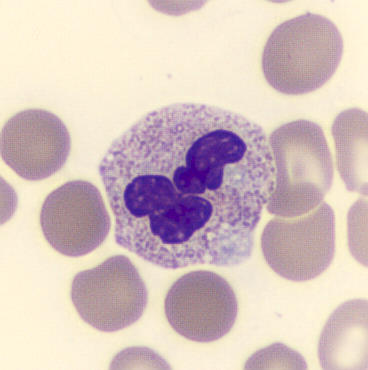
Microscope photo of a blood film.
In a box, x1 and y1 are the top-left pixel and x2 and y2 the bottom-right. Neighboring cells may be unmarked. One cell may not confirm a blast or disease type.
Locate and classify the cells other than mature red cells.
Neutrophil: x1=97 y1=99 x2=276 y2=274